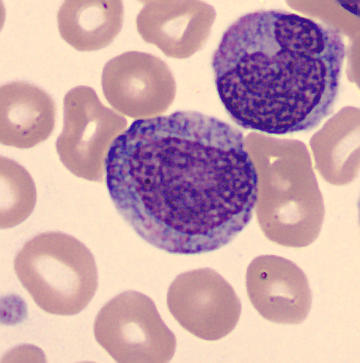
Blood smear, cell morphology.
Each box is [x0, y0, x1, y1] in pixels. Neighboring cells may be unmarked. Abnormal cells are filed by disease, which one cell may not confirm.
Myelocyte: [103, 106, 260, 254]
Monocyte: [210, 3, 346, 138]